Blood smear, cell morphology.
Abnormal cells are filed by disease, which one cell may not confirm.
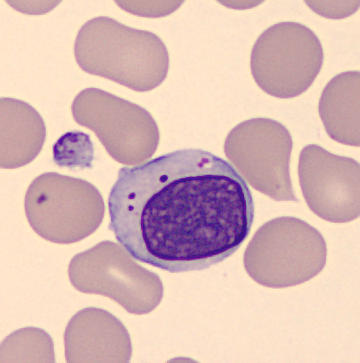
Cell type: large granular lymphocyte.